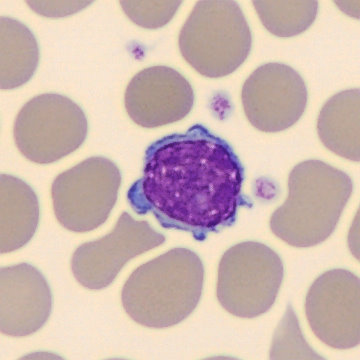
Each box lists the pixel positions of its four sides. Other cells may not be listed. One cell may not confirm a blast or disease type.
Peripheral blood smear.
Lymphocyte: left=127, top=120, right=248, bottom=241